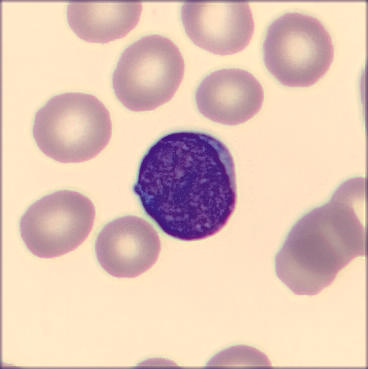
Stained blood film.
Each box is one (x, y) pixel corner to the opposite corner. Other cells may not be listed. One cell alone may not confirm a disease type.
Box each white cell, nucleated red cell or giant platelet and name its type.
Lymphoblast: (131, 126) to (238, 241)